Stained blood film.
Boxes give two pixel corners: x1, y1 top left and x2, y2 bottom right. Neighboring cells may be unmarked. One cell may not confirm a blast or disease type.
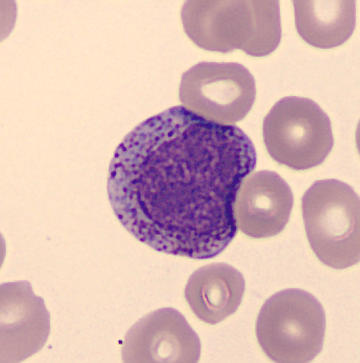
Promyelocyte: x1=104 y1=105 x2=257 y2=261